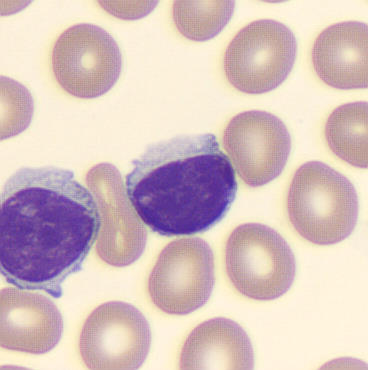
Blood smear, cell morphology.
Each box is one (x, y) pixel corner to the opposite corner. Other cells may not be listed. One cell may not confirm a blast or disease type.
(0, 163) to (102, 299): chronic lymphocytic leukemia cell
(125, 128) to (239, 238): chronic lymphocytic leukemia cell